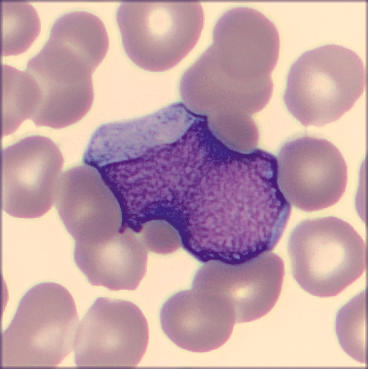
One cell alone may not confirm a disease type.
Peripheral blood smear.
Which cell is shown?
Myeloblast.